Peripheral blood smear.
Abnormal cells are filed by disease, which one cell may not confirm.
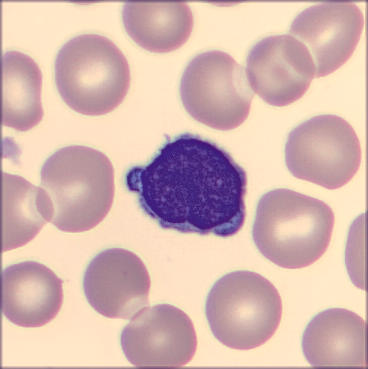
Lymphocyte.